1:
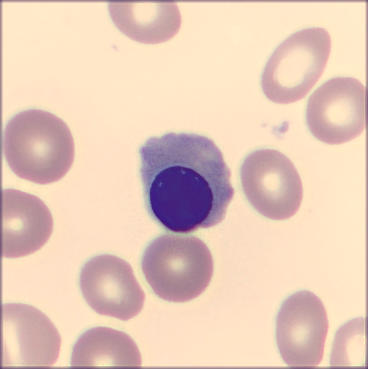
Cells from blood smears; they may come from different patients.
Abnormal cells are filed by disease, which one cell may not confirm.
Erythroblast.
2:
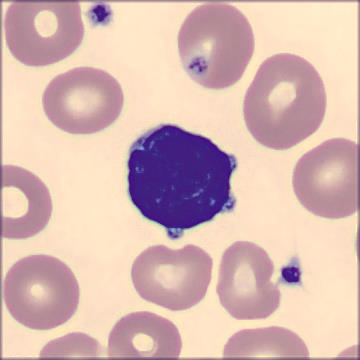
Sézary cell.